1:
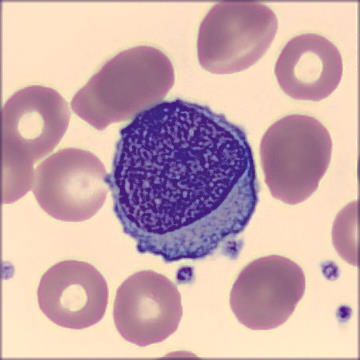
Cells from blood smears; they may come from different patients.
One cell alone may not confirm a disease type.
Myeloblast.
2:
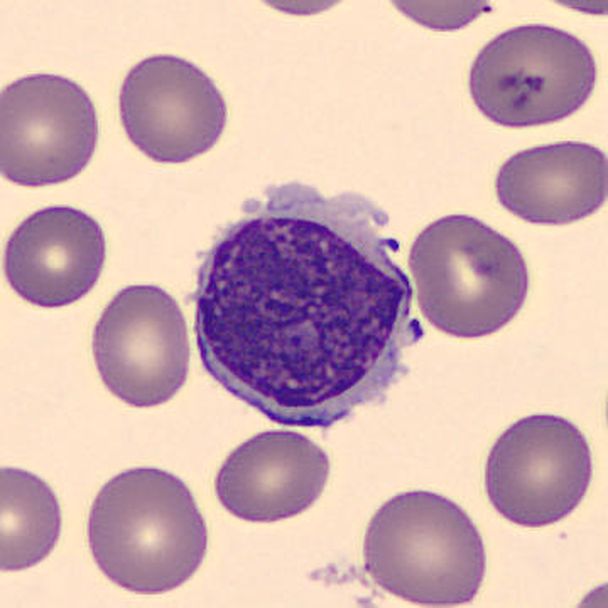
Marginal zone lymphoma cell.